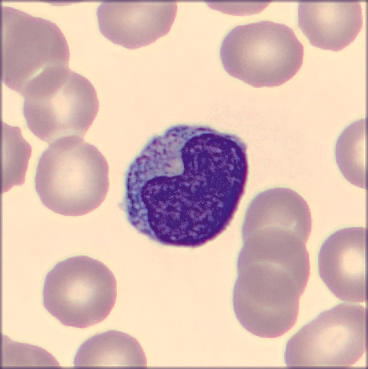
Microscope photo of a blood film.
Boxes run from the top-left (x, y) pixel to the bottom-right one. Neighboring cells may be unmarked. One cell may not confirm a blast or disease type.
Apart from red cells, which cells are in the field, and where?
Large granular lymphocyte: (120, 122) to (249, 249)